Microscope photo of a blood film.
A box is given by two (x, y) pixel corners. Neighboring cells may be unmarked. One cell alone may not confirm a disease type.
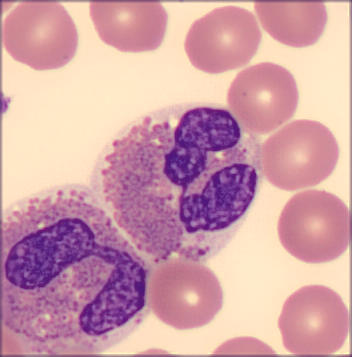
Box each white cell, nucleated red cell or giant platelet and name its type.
Eosinophil: (1, 184)-(151, 355)
Eosinophil: (94, 100)-(264, 264)